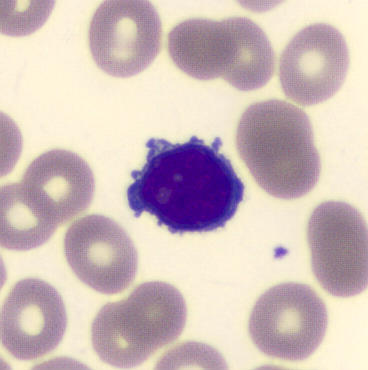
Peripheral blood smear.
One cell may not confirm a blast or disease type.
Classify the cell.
This is a lymphocyte.